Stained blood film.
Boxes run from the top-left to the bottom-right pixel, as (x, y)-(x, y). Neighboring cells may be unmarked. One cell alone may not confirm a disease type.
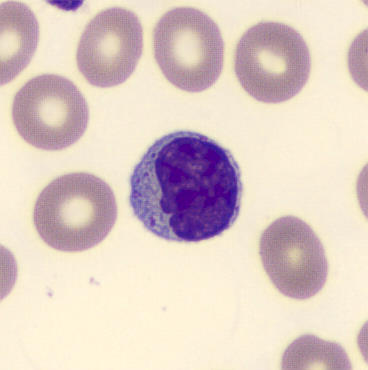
Large granular lymphocyte: (127, 126)-(244, 244)